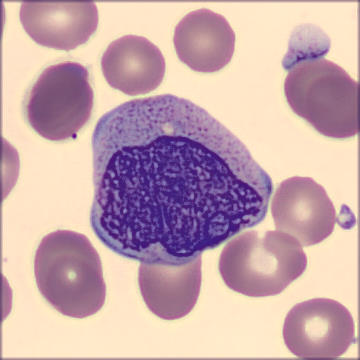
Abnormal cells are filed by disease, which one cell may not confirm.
Blood smear, cell morphology.
This is an acute promyelocytic leukemia (AML-M3) cell.